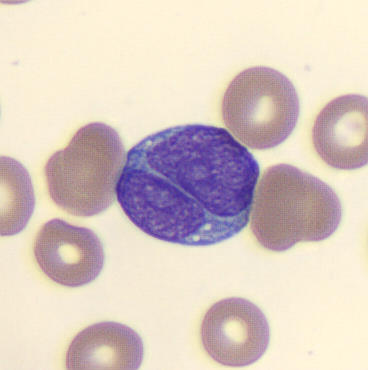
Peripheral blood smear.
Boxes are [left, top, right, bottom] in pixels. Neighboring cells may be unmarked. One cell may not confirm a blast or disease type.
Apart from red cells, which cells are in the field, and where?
Myeloblast: [112, 119, 264, 251]